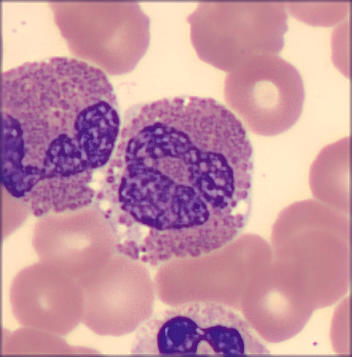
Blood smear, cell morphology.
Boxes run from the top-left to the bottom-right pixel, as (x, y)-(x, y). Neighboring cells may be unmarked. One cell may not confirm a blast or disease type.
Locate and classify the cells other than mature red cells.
Eosinophil: (1, 57)-(122, 216)
Eosinophil: (100, 93)-(255, 266)
Eosinophil: (125, 300)-(276, 356)
3 cells are marked: eosinophil (3).